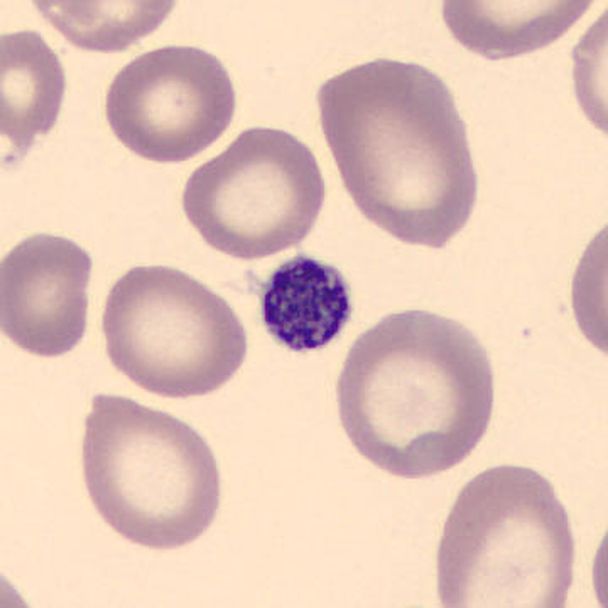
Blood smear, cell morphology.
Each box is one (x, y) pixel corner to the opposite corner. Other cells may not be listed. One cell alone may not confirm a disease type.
Giant platelet: (258, 240) to (382, 348)